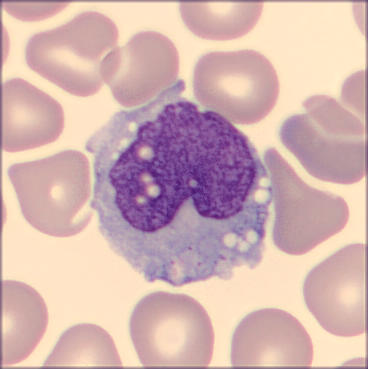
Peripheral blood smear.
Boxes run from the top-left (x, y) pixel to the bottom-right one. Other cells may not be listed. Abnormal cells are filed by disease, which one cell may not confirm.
Monocyte: (87, 82) to (268, 289)